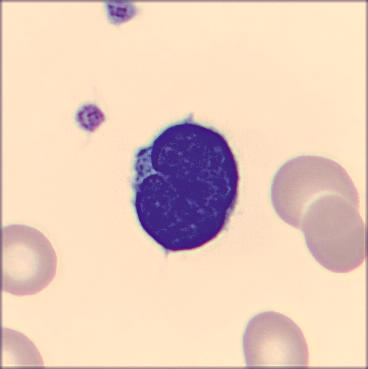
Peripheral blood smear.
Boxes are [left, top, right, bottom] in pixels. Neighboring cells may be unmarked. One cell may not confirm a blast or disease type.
Sézary cell: [129, 117, 241, 253]